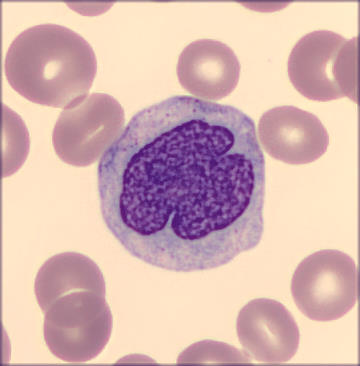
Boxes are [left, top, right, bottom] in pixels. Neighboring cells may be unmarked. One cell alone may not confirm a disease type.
Microscope photo of a blood film.
Monocyte: [94, 94, 268, 274]